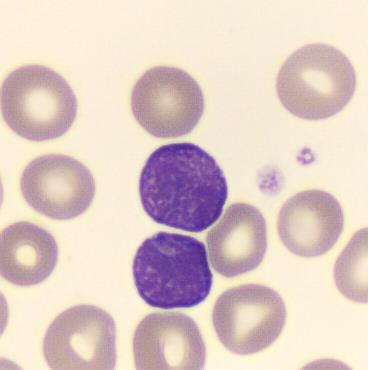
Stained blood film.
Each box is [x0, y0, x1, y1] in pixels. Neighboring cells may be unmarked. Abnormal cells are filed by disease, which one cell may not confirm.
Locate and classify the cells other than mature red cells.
Follicular lymphoma cell: [128, 229, 215, 310]
Follicular lymphoma cell: [135, 140, 228, 233]